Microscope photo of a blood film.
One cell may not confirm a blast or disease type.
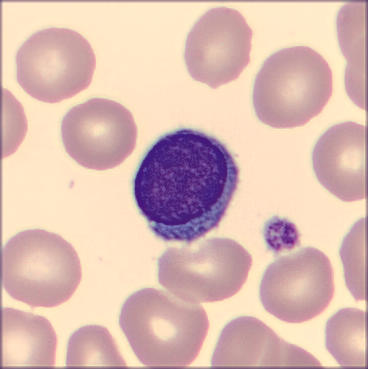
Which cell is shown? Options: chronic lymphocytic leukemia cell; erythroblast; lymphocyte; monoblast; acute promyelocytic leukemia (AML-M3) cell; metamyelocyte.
The cell is a lymphocyte.